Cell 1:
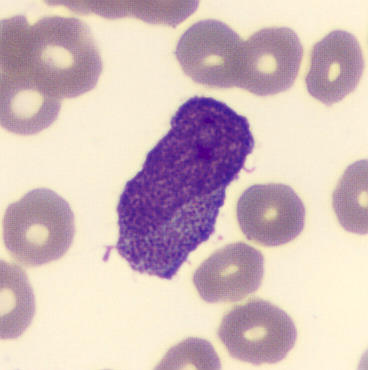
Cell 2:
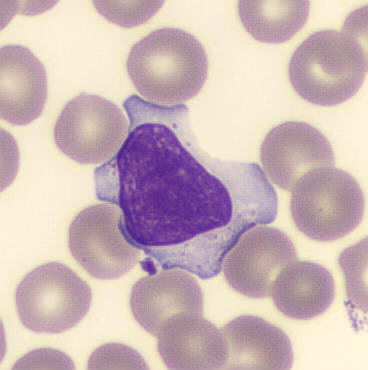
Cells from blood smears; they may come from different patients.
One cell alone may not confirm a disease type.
Cell 1: acute promyelocytic leukemia (AML-M3) cell
Cell 2: hyperbasophilic/activated lymphocyte